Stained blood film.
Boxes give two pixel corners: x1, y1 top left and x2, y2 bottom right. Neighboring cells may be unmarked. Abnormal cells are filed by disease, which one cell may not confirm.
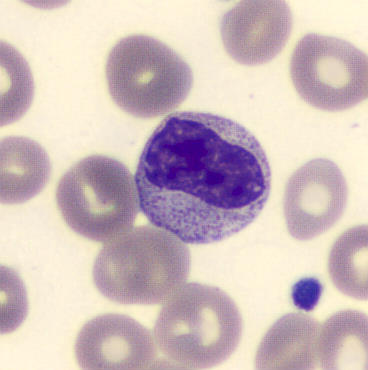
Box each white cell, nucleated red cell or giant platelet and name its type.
Metamyelocyte: x1=130 y1=106 x2=274 y2=246